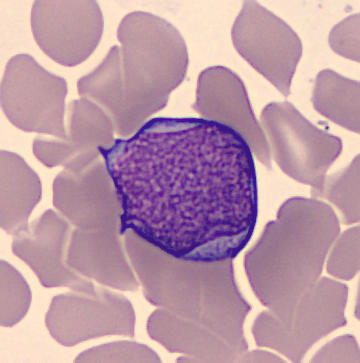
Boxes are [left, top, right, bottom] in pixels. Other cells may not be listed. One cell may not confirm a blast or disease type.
Blood smear, cell morphology.
Myeloblast: [103, 114, 258, 276]